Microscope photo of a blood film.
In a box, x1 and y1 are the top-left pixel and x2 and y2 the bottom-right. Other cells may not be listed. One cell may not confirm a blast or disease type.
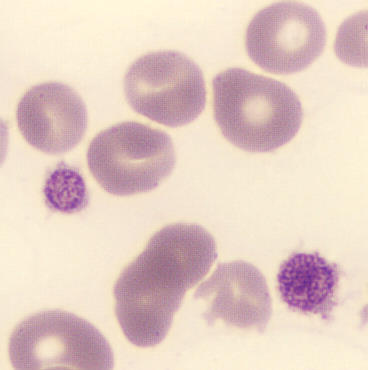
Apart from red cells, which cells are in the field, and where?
Giant platelet: x1=267 y1=241 x2=335 y2=330